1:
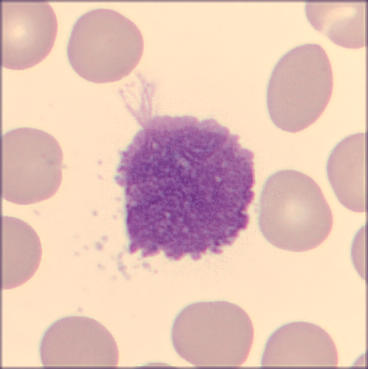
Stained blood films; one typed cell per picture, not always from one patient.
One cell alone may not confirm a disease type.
Lysed cell.
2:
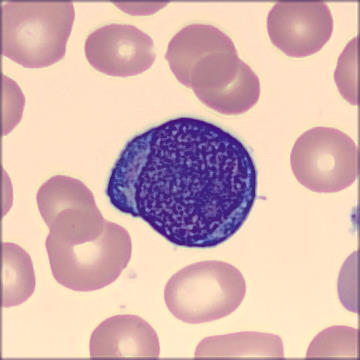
Lymphoblast.